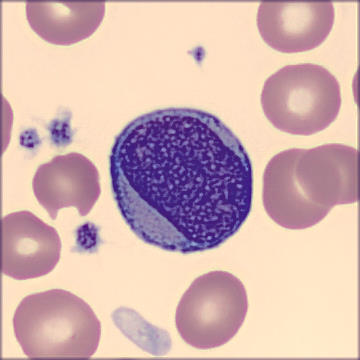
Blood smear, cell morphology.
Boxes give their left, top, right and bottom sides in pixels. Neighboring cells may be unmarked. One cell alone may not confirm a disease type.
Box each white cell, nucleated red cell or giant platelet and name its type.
Myeloblast: left=108, top=103, right=255, bottom=252